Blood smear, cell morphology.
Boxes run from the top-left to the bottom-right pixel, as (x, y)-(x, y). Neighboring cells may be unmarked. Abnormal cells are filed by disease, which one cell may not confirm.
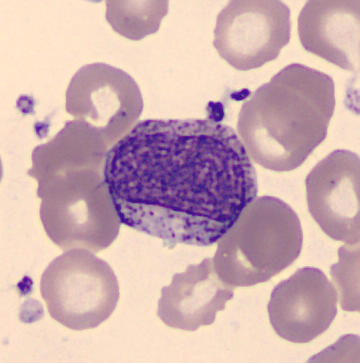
(102, 113)-(255, 248): myelocyte